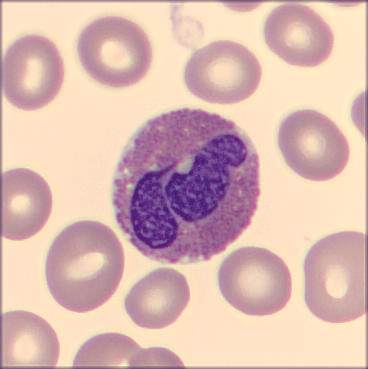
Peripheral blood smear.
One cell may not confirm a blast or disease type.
Eosinophil.